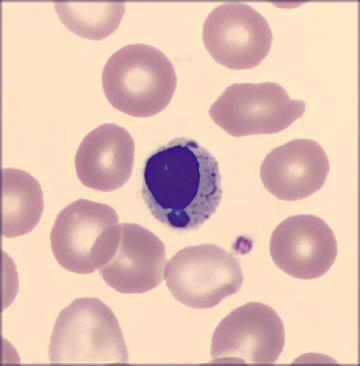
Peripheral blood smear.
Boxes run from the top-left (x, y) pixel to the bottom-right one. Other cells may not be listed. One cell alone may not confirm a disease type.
(141, 135) to (221, 229): erythroblast